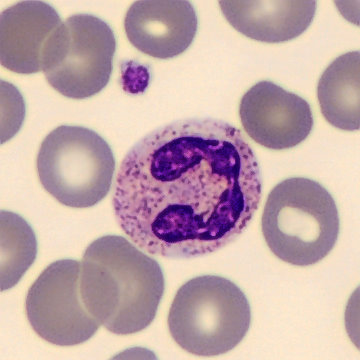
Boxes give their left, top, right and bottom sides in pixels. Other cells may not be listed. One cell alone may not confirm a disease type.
Blood smear, cell morphology.
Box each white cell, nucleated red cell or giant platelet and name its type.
Neutrophil: left=110, top=114, right=264, bottom=261